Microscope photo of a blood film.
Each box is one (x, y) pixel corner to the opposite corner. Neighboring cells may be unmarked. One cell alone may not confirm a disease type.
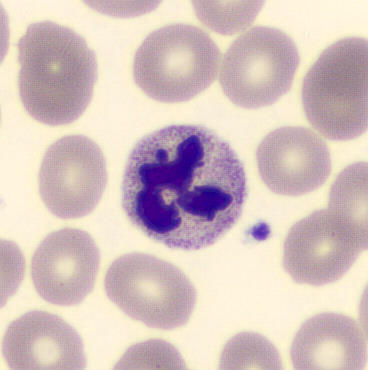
Neutrophil: (119, 121) to (249, 251)